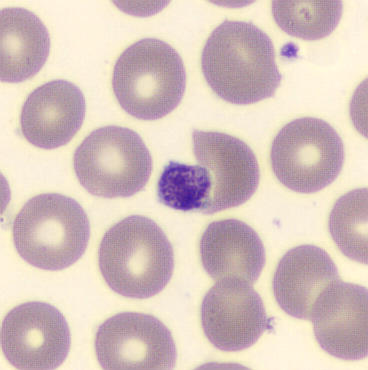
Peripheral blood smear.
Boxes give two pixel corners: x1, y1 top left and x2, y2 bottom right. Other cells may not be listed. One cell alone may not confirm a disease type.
Giant platelet: x1=140 y1=153 x2=228 y2=239